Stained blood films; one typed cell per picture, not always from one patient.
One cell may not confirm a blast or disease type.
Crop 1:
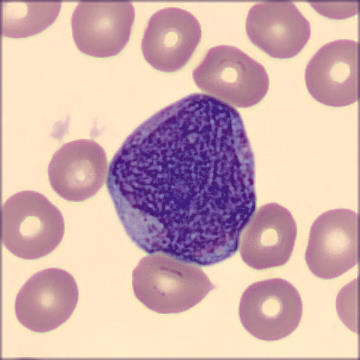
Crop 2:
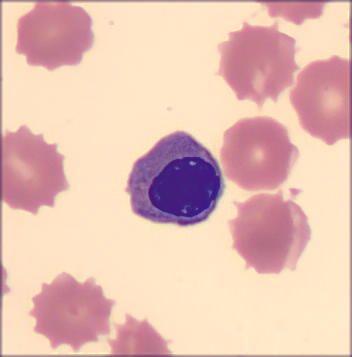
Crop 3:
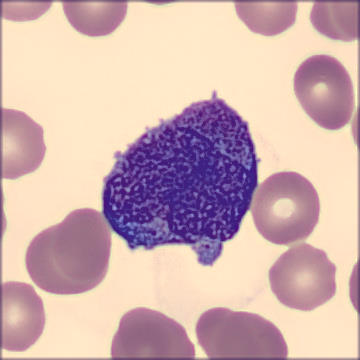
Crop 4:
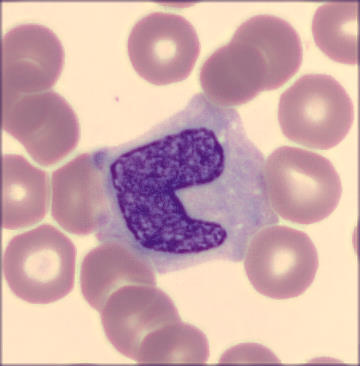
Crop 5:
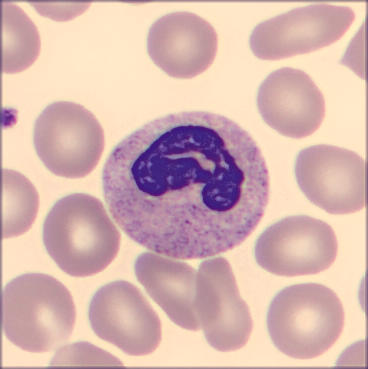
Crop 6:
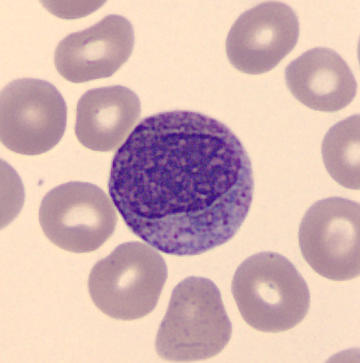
Crop 1: acute promyelocytic leukemia (AML-M3) cell
Crop 2: erythroblast
Crop 3: acute promyelocytic leukemia (AML-M3) cell
Crop 4: monocyte
Crop 5: neutrophil
Crop 6: myelocyte